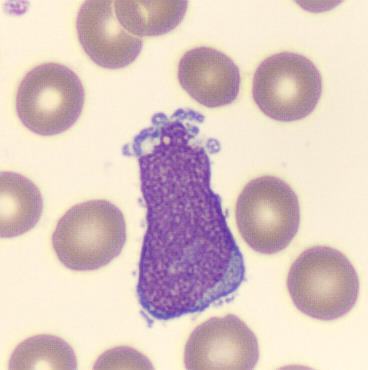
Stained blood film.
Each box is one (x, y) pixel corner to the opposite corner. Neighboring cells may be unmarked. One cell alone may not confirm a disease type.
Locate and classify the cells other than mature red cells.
Undifferentiated blast: (124, 101) to (248, 326)